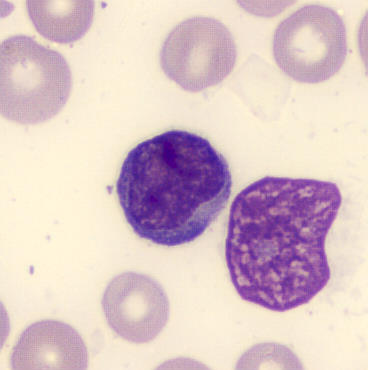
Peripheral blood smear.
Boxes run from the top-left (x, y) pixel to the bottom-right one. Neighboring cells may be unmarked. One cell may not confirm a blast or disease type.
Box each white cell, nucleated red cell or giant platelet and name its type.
Lymphoblast: (114, 125) to (234, 250)
Lysed cell: (236, 156) to (357, 311)